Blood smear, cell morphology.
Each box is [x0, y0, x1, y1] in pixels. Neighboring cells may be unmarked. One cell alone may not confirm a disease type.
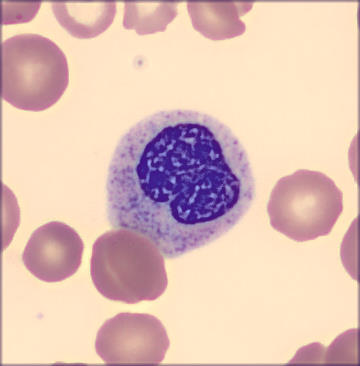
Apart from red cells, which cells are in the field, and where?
Metamyelocyte: [103, 104, 254, 257]